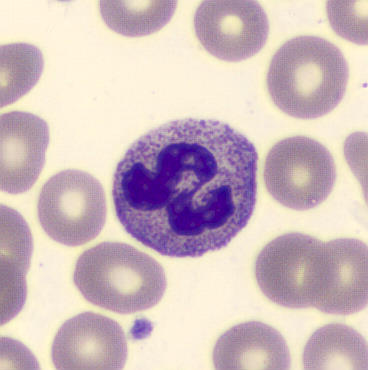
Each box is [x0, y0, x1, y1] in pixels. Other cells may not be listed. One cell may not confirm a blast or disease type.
Microscope photo of a blood film.
[109, 115, 262, 262]: neutrophil